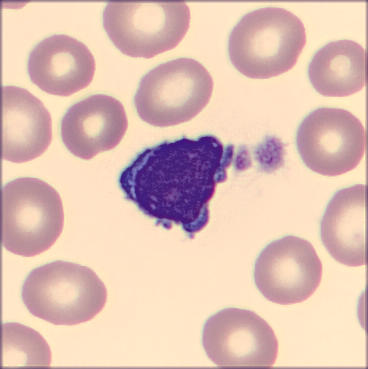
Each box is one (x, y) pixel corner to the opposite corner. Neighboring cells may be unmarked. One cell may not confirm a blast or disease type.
Blood smear, cell morphology.
Chronic lymphocytic leukemia cell: (116, 132) to (229, 235)